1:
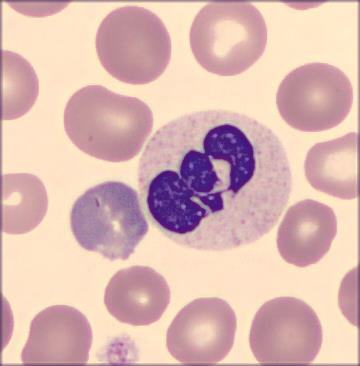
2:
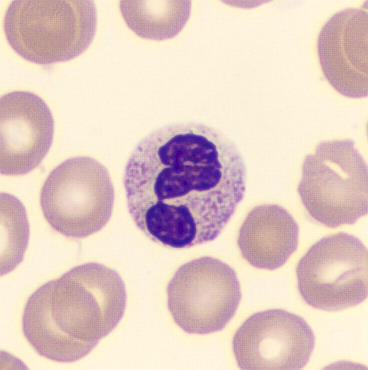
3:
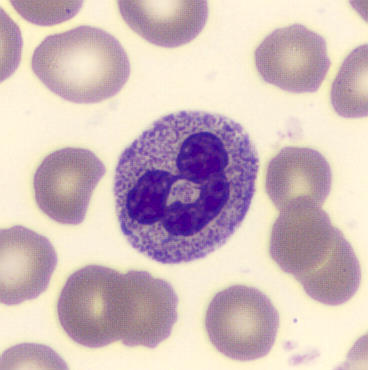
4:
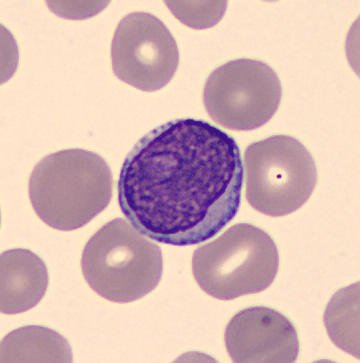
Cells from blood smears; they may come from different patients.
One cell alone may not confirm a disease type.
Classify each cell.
1: neutrophil
2: neutrophil
3: neutrophil
4: chronic lymphocytic leukemia cell